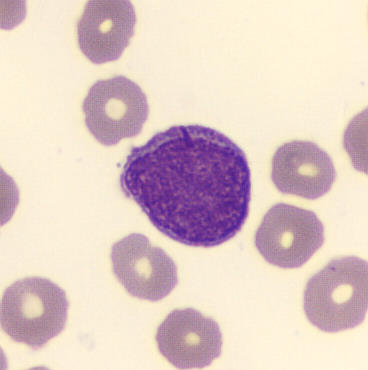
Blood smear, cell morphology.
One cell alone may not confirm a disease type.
This is an acute promyelocytic leukemia (AML-M3) cell.